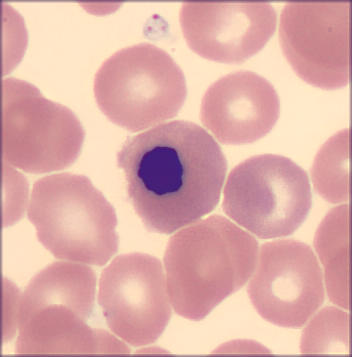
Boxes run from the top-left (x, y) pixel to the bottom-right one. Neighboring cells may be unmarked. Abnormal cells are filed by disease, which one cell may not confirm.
Microscope photo of a blood film.
Erythroblast: (117, 119) to (228, 233)